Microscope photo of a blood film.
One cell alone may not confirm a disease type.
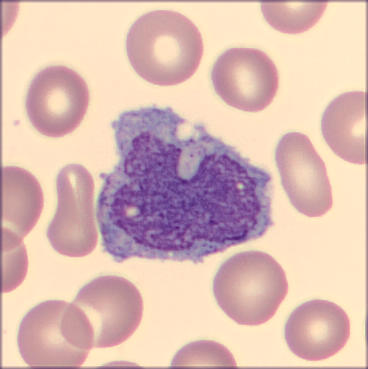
Cell type: monocyte.